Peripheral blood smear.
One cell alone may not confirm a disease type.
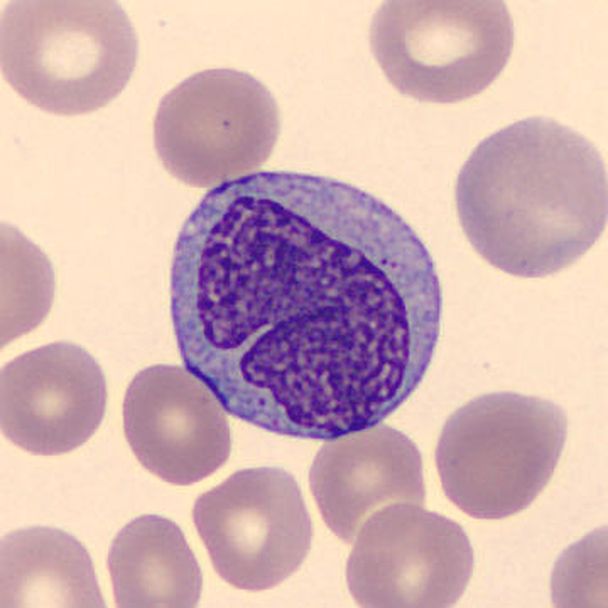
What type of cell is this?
This is a monoblast.